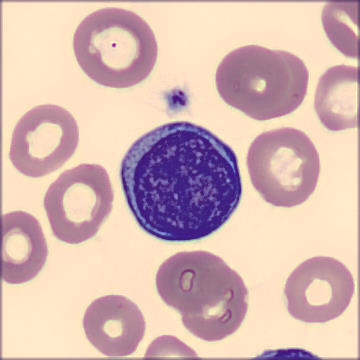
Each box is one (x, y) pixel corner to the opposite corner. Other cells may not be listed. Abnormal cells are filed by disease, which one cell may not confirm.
Stained blood film.
(120, 120) to (244, 244): lymphocyte